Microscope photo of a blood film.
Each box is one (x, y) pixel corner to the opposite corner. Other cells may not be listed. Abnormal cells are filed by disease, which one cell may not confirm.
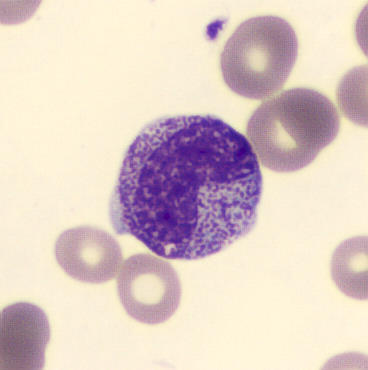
Metamyelocyte: (107, 112) to (266, 263)